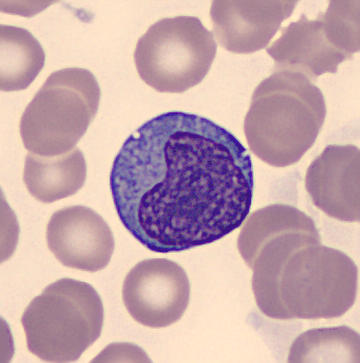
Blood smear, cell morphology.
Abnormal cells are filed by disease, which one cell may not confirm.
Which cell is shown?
This is a hyperbasophilic/activated lymphocyte.